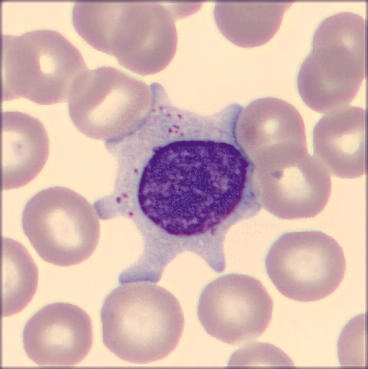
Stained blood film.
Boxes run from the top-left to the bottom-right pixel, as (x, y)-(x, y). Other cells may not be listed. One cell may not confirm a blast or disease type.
(111, 95)-(260, 269): large granular lymphocyte